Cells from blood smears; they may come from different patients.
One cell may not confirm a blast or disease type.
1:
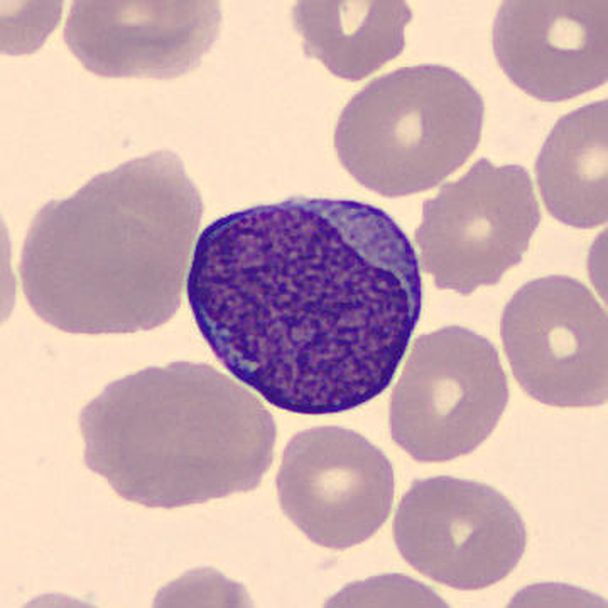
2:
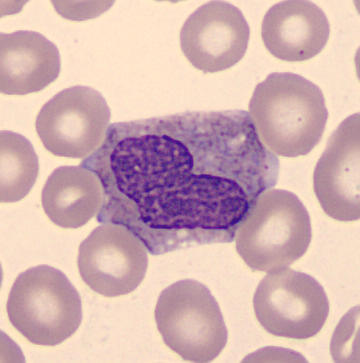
1: myeloblast
2: metamyelocyte